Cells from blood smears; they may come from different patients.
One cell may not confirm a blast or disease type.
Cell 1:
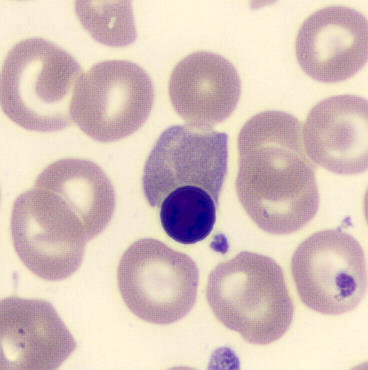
Erythroblast.
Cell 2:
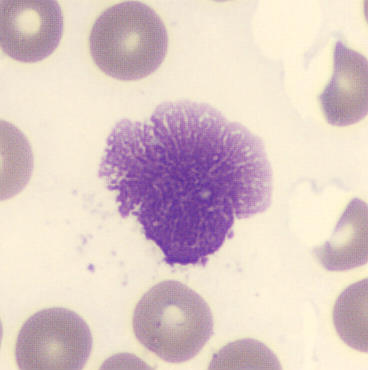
Lysed cell.
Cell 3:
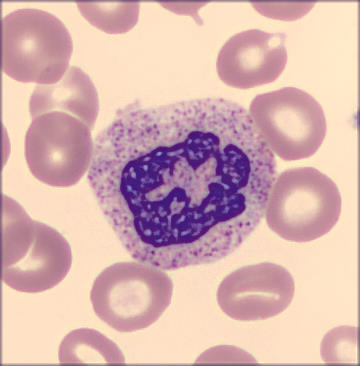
Neutrophil.